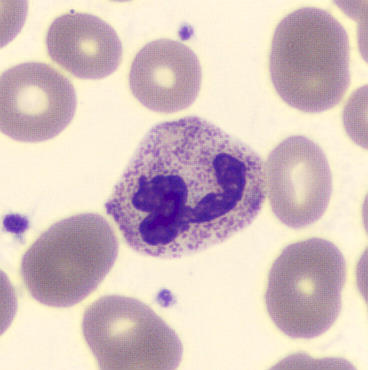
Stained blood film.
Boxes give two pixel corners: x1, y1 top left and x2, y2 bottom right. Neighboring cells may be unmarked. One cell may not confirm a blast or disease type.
Neutrophil: x1=105 y1=115 x2=267 y2=261